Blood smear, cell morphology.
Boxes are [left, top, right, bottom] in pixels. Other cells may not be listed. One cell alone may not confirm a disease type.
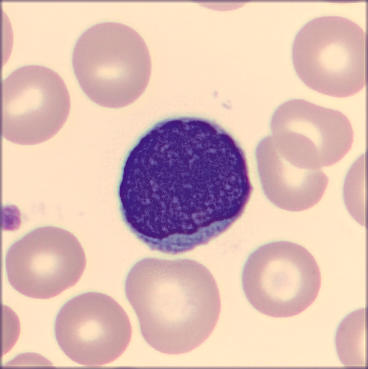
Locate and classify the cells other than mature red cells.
Sézary cell: [114, 114, 252, 257]